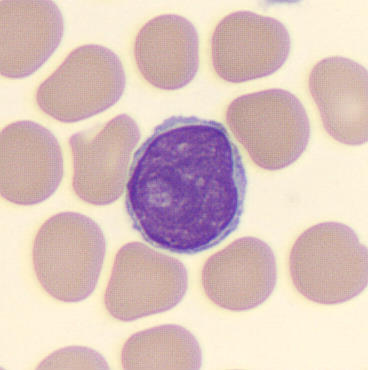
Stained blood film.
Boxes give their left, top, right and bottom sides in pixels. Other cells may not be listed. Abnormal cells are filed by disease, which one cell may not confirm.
Mantle cell lymphoma cell: left=124, top=113, right=250, bottom=257